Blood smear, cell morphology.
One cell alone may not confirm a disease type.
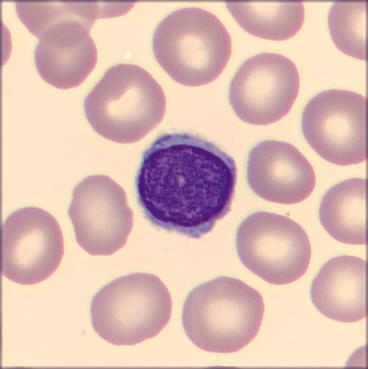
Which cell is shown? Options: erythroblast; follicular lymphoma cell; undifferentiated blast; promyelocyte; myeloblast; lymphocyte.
The cell is a lymphocyte.